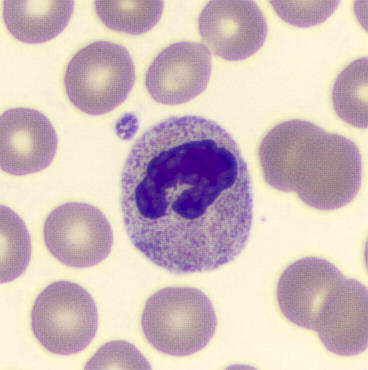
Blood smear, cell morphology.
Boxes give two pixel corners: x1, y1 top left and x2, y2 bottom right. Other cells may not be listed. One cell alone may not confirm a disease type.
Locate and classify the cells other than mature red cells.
Neutrophil: x1=115 y1=113 x2=258 y2=278